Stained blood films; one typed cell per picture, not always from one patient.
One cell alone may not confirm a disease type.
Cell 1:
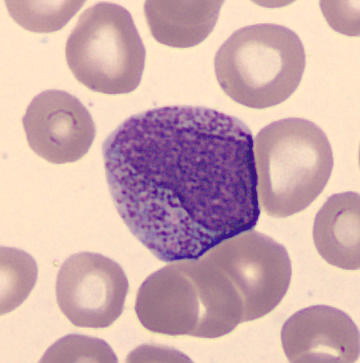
Promyelocyte.
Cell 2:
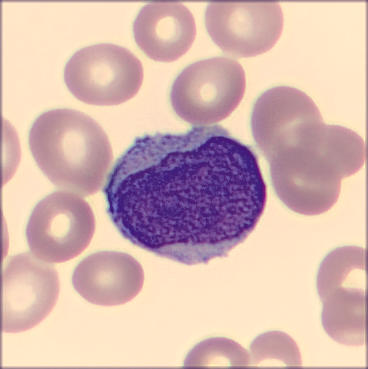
Acute promyelocytic leukemia (AML-M3) cell.